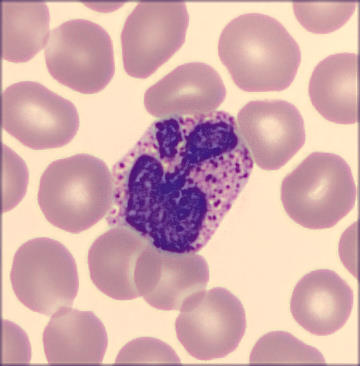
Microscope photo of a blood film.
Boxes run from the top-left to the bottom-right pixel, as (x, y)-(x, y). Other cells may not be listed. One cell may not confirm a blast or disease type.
Basophil: (110, 106)-(253, 255)